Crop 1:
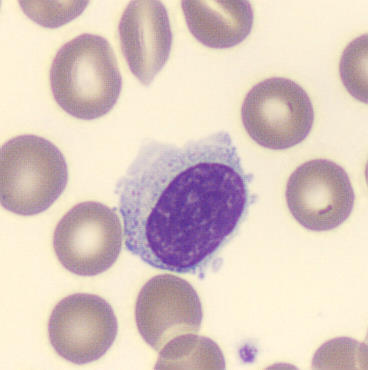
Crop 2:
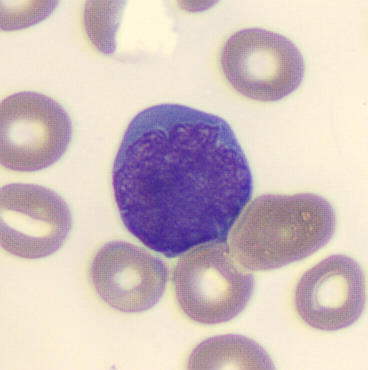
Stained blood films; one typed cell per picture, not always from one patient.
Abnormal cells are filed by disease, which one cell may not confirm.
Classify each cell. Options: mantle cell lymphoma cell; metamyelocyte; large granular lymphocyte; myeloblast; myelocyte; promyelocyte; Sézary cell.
Crop 1: large granular lymphocyte
Crop 2: myeloblast